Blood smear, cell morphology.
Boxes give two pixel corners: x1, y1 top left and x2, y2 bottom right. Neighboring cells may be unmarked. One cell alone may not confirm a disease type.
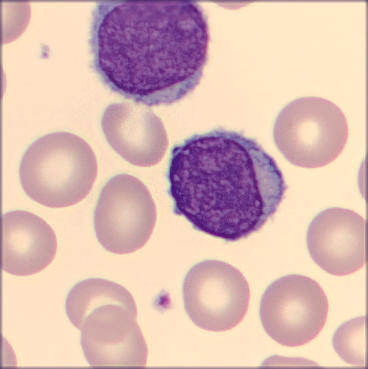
Marginal zone lymphoma cell: x1=64 y1=2 x2=224 y2=101
Marginal zone lymphoma cell: x1=165 y1=124 x2=286 y2=241